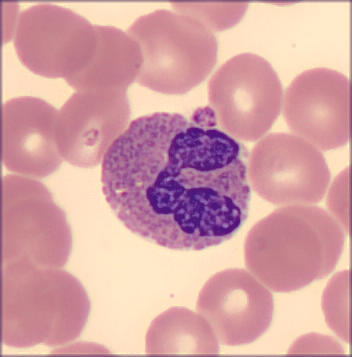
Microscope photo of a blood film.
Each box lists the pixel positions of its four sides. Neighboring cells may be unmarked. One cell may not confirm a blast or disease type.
Eosinophil: left=98, top=108, right=250, bottom=253